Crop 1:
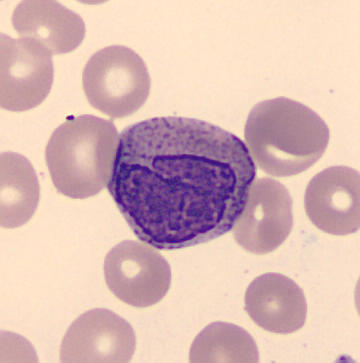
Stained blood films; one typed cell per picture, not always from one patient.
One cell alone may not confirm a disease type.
Metamyelocyte.
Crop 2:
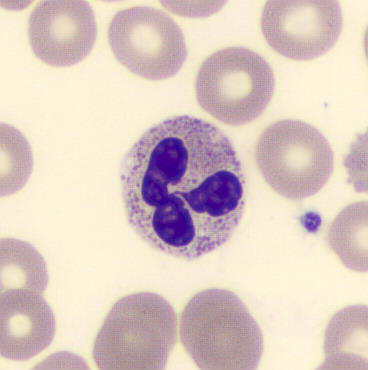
Neutrophil.